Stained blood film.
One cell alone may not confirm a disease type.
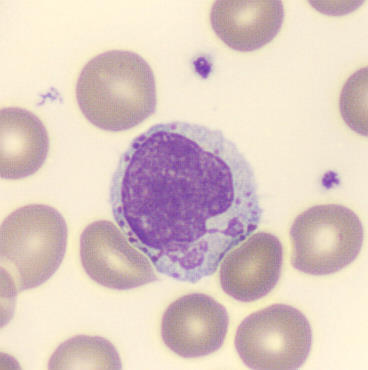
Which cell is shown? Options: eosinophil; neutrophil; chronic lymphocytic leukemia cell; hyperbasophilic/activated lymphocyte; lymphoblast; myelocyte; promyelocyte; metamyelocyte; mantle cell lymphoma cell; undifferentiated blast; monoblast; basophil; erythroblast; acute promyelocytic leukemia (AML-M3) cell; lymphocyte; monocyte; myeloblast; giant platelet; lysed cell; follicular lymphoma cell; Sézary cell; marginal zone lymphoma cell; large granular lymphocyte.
The cell is a large granular lymphocyte.